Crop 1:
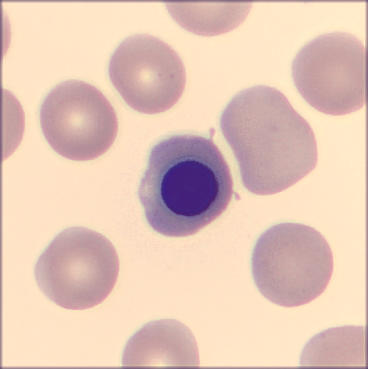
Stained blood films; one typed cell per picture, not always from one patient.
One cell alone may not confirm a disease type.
Erythroblast.
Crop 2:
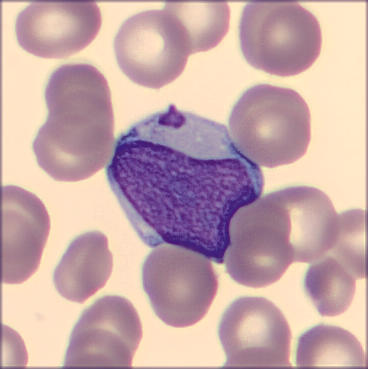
Myeloblast.